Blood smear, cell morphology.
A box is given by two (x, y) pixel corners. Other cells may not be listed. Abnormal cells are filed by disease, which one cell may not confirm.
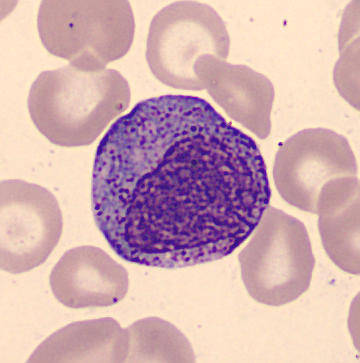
Promyelocyte: (88, 92)-(272, 271)